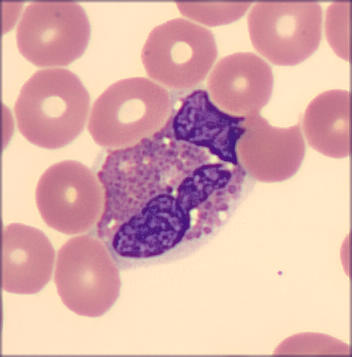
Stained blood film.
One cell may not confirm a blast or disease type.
The cell is an eosinophil.